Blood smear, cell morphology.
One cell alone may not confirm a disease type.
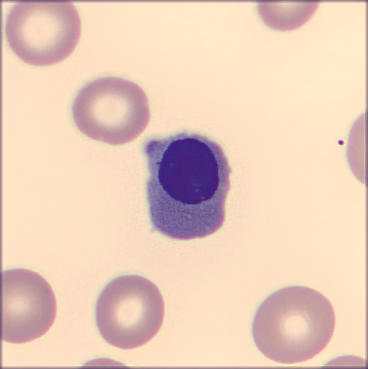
Erythroblast.